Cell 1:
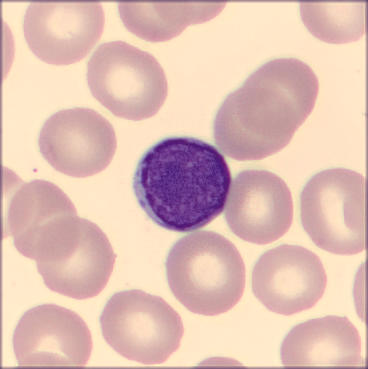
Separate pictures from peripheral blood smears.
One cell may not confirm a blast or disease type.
Lymphocyte.
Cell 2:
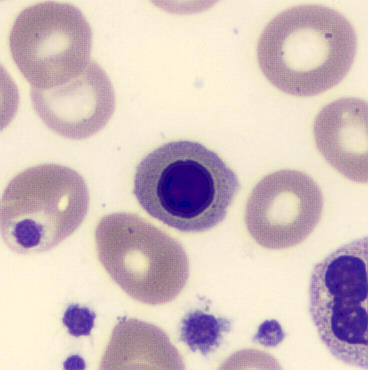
Erythroblast.
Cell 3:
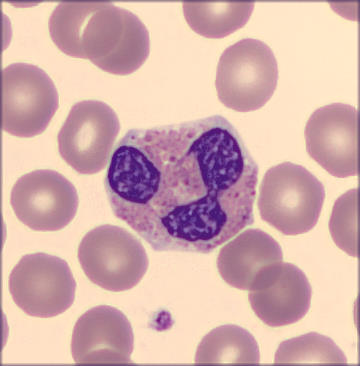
Eosinophil.
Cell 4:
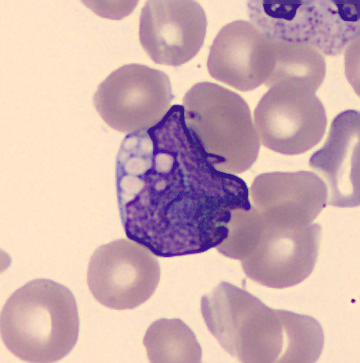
Myeloblast.